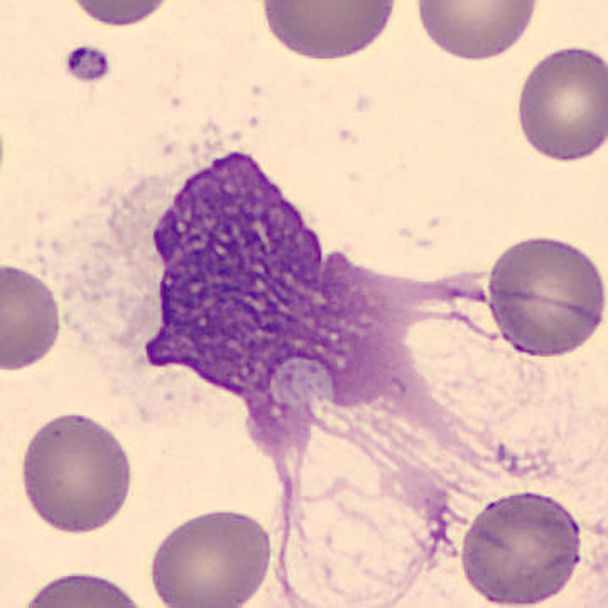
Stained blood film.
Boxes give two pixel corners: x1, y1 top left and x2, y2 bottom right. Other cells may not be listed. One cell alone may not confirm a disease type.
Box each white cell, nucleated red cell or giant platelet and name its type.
Lysed cell: x1=145 y1=146 x2=366 y2=463